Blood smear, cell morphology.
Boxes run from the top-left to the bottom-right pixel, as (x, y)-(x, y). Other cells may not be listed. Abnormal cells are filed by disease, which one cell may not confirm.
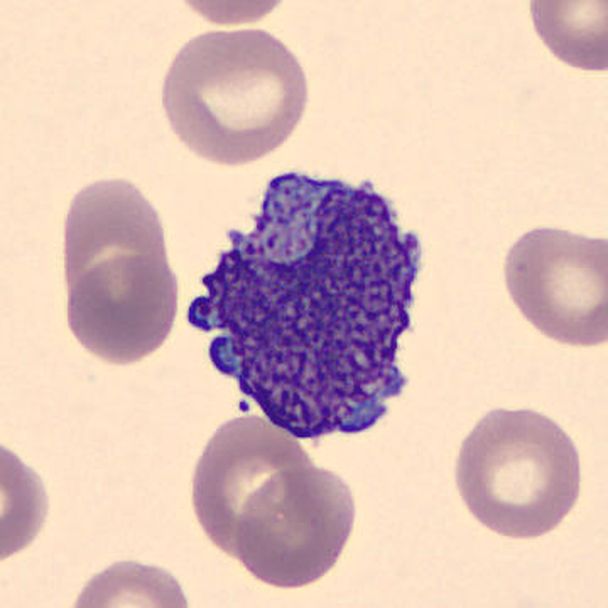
Myeloblast: (191, 170)-(427, 442)